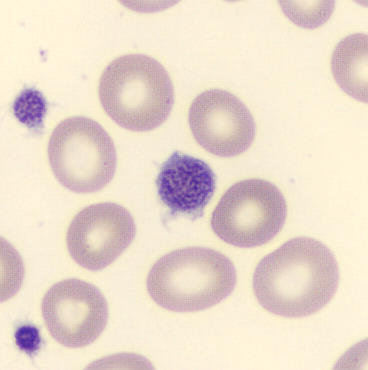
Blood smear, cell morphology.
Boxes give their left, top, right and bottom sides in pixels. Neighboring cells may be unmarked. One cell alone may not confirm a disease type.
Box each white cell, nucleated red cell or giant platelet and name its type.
Giant platelet: left=153, top=153, right=217, bottom=220